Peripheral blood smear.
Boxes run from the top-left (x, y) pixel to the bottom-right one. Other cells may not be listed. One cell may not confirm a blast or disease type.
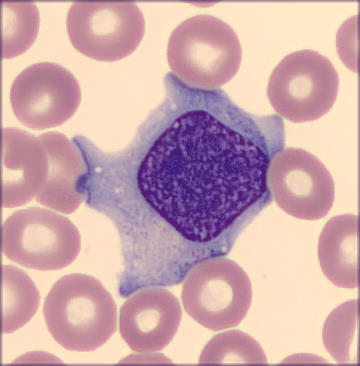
Hyperbasophilic/activated lymphocyte: (59, 30) to (238, 246)